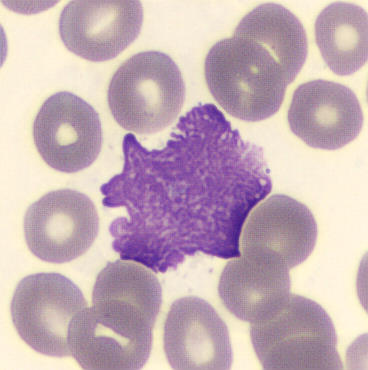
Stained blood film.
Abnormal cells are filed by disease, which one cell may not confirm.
Cell type: lysed cell.